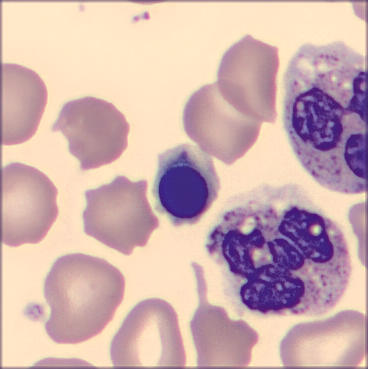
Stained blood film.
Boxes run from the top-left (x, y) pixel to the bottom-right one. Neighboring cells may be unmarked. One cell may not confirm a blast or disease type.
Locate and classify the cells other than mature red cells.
Erythroblast: (153, 144) to (218, 223)
Neutrophil: (217, 193) to (353, 316)
Neutrophil: (267, 36) to (368, 188)
3 cells are marked: neutrophil (2) and erythroblast (1).